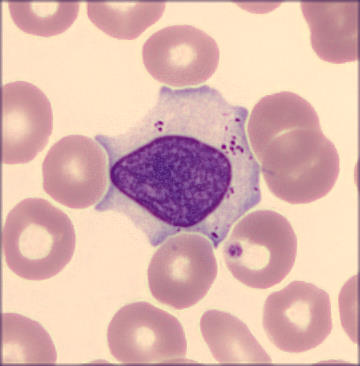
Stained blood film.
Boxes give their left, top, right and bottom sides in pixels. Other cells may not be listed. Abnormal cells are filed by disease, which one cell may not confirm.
Large granular lymphocyte: left=98, top=84, right=259, bottom=252